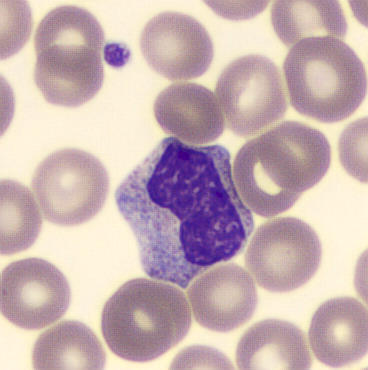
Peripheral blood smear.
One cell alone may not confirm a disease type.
This is a metamyelocyte.